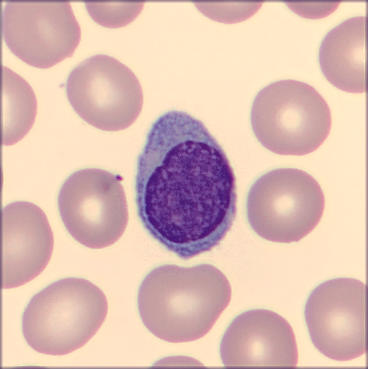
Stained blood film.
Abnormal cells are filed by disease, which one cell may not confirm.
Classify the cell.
This is a lymphocyte.